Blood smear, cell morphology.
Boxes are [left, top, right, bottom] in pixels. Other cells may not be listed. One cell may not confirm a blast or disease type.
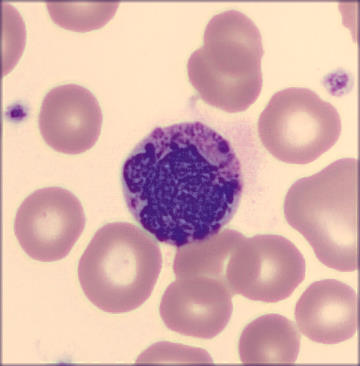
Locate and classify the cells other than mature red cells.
Basophil: [120, 120, 244, 246]